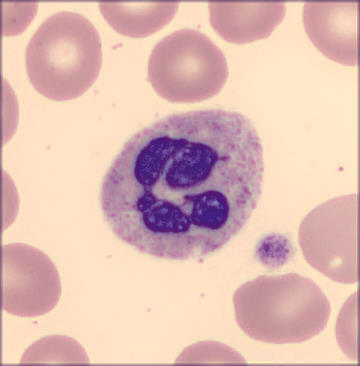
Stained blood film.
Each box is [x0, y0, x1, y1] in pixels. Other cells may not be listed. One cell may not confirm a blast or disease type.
Neutrophil: [99, 108, 264, 262]